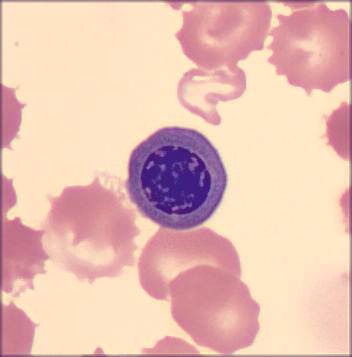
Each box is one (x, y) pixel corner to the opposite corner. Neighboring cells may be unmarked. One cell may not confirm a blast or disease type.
Peripheral blood smear.
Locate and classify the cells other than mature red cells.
Erythroblast: (125, 123) to (229, 230)